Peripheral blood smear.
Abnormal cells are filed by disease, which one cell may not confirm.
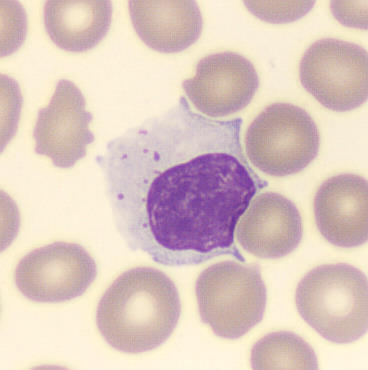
This is a large granular lymphocyte.